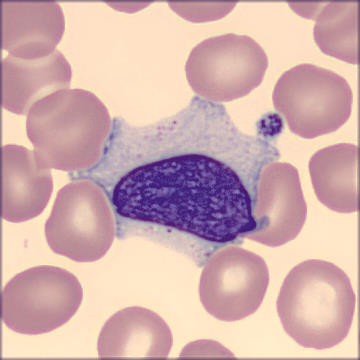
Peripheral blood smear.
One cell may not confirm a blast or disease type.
Cell type: large granular lymphocyte.